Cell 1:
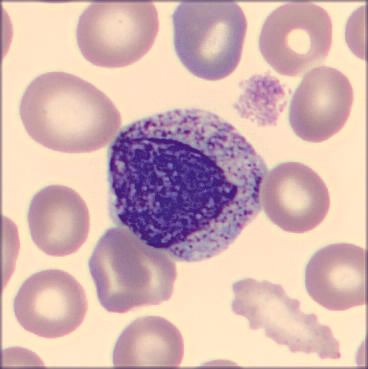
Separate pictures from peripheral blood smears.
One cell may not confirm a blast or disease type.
Myelocyte.
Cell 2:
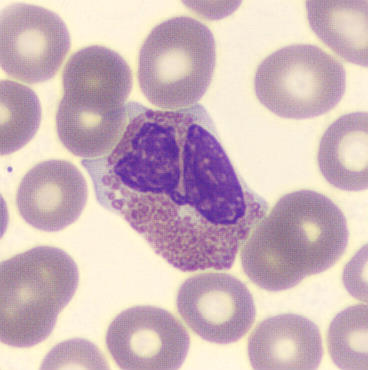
Eosinophil.
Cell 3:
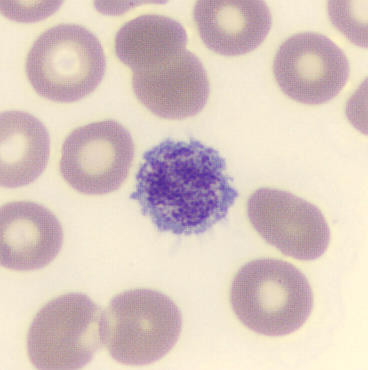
Giant platelet.
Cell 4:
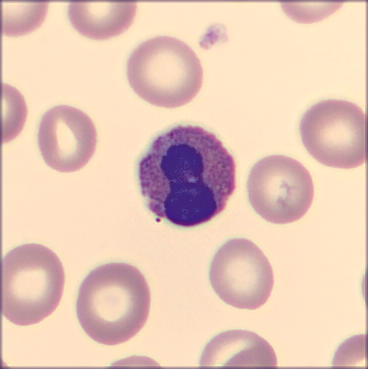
Eosinophil.